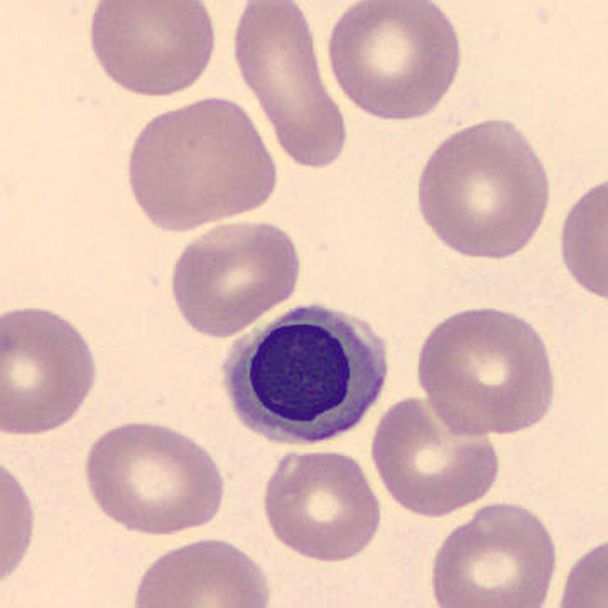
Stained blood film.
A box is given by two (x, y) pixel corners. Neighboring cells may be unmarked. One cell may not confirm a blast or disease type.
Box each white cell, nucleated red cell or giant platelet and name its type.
Erythroblast: (227, 300)-(390, 446)